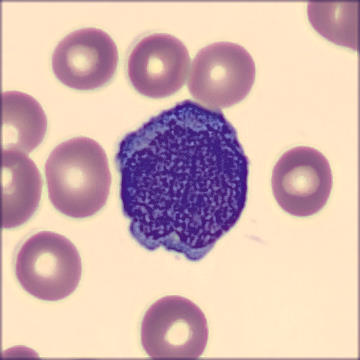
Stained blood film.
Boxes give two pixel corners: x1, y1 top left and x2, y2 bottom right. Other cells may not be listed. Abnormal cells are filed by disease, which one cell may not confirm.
Acute promyelocytic leukemia (AML-M3) cell: x1=113 y1=99 x2=252 y2=262